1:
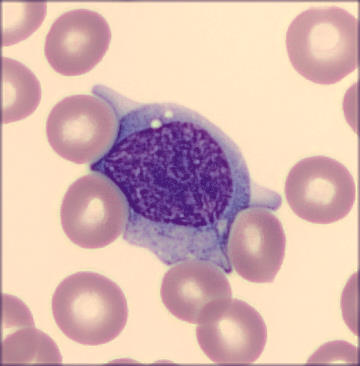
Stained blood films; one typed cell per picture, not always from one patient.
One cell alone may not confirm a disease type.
Hyperbasophilic/activated lymphocyte.
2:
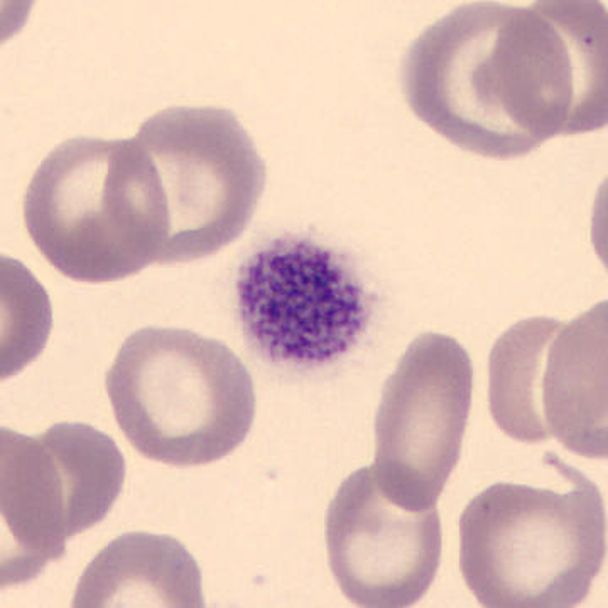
Giant platelet.